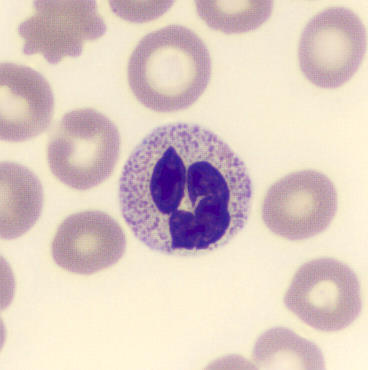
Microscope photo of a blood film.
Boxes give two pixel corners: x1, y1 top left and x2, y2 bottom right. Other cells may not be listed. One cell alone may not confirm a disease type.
Neutrophil: x1=115 y1=120 x2=255 y2=261